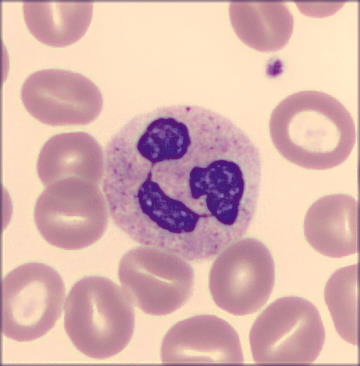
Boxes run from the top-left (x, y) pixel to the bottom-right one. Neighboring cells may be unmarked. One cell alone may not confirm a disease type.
Blood smear, cell morphology.
(101, 102) to (262, 261): neutrophil